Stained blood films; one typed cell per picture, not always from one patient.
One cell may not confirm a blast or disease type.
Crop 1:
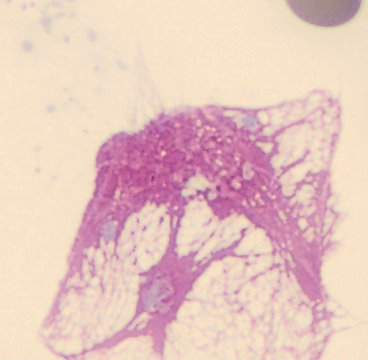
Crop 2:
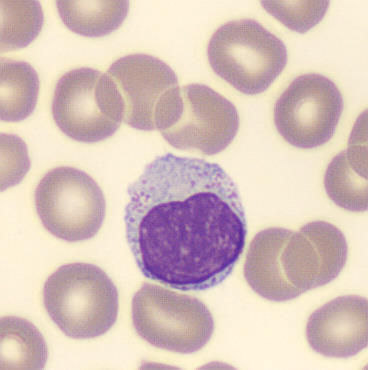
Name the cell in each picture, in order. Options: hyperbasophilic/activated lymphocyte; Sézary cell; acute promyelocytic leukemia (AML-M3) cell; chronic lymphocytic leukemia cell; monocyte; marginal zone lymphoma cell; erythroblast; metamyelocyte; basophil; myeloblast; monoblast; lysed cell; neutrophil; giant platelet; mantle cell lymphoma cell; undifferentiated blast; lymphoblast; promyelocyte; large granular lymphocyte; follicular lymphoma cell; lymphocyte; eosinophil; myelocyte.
Crop 1: lysed cell
Crop 2: large granular lymphocyte